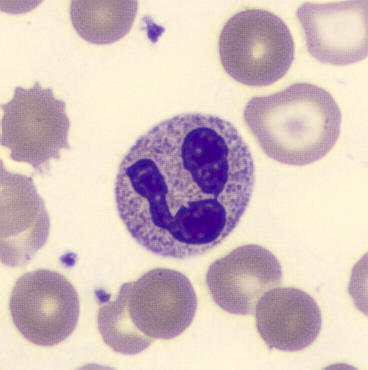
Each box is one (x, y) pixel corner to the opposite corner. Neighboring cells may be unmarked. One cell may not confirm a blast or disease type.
Blood smear, cell morphology.
(114, 108) to (256, 260): neutrophil